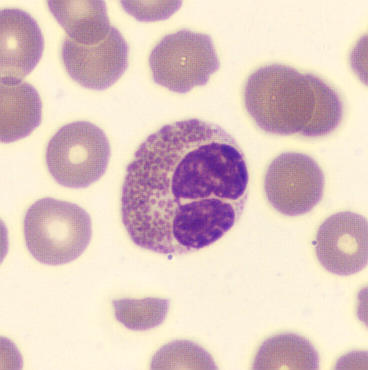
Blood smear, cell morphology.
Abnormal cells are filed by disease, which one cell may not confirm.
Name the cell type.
Eosinophil.